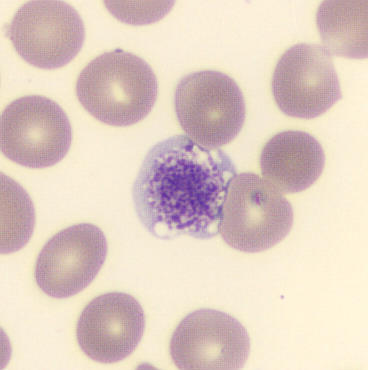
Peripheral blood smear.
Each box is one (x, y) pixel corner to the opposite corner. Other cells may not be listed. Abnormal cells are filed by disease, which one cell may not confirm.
Giant platelet: (130, 134) to (236, 242)